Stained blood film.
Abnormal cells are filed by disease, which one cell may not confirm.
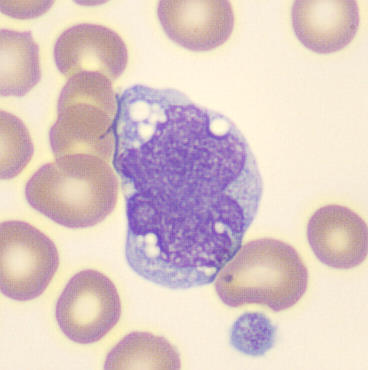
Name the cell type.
The cell is a monocyte.